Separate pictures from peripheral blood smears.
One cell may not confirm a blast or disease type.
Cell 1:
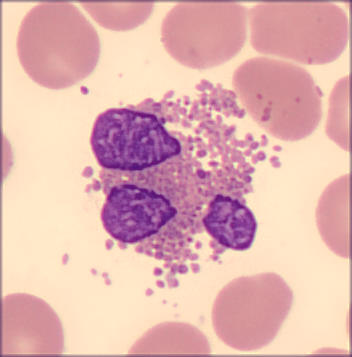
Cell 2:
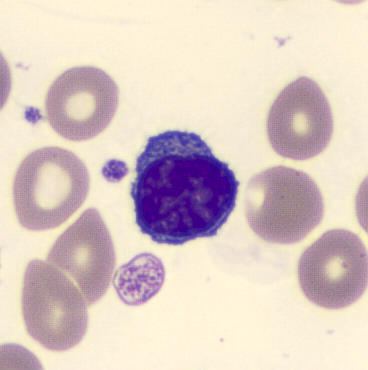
Cell 1: eosinophil
Cell 2: lymphocyte